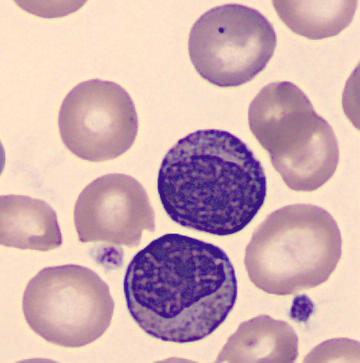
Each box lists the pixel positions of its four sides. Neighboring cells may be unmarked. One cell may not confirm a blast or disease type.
Peripheral blood smear.
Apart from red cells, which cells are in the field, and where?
Myelocyte: left=123, top=233, right=238, bottom=344
Myelocyte: left=155, top=126, right=268, bottom=237